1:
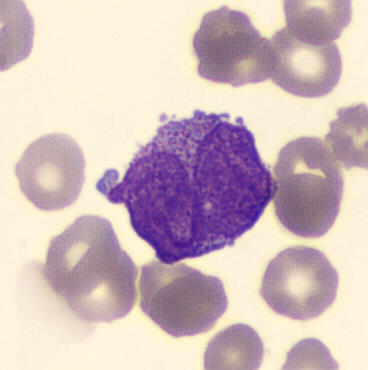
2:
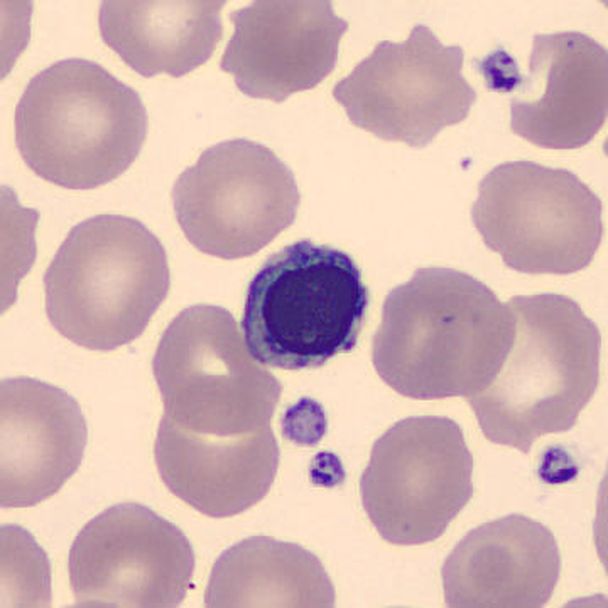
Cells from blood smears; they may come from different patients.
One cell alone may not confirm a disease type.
1: acute promyelocytic leukemia (AML-M3) cell
2: erythroblast